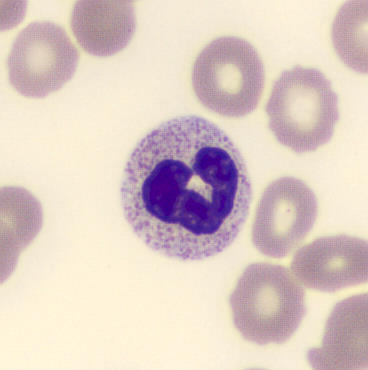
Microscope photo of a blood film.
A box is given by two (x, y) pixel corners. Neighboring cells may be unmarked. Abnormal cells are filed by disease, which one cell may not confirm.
(118, 114)-(256, 264): neutrophil